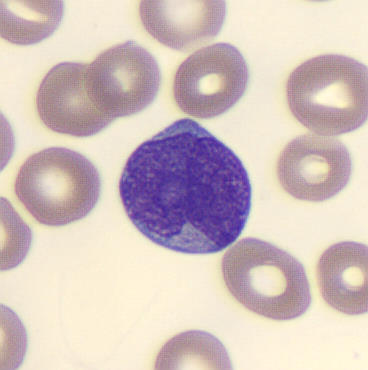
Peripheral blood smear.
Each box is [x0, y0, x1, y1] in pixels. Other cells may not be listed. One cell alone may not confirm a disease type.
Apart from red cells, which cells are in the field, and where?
Myeloblast: [116, 116, 256, 258]